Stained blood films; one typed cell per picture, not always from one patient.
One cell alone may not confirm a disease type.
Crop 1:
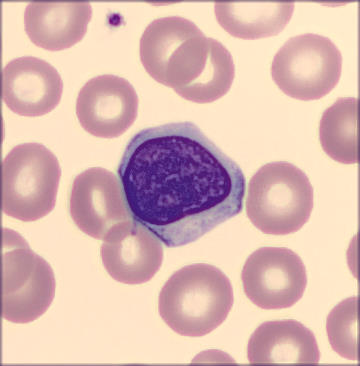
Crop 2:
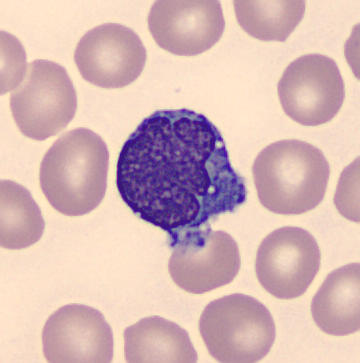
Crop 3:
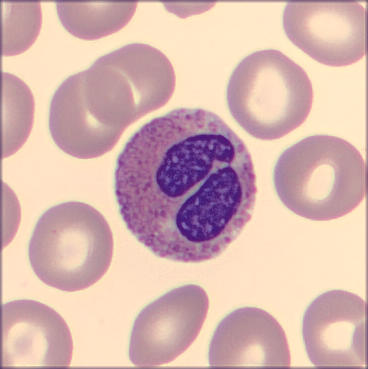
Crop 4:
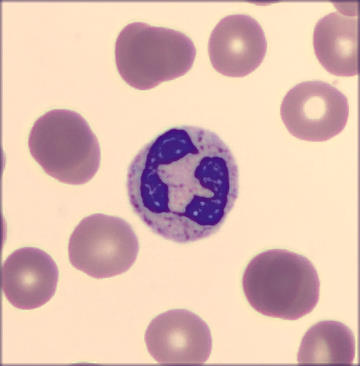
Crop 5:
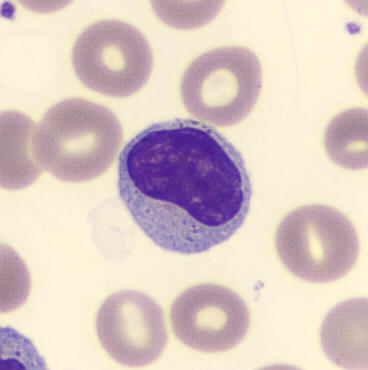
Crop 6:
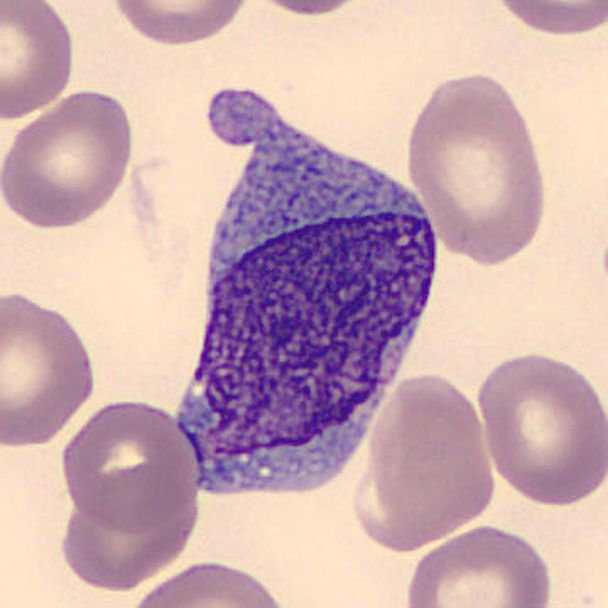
Crop 1: lymphocyte
Crop 2: monocyte
Crop 3: eosinophil
Crop 4: neutrophil
Crop 5: lymphocyte
Crop 6: monoblast